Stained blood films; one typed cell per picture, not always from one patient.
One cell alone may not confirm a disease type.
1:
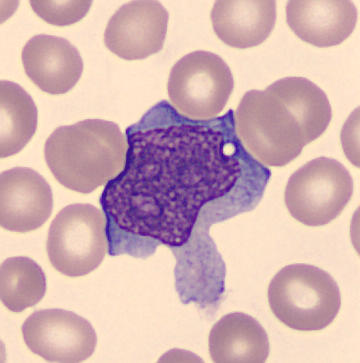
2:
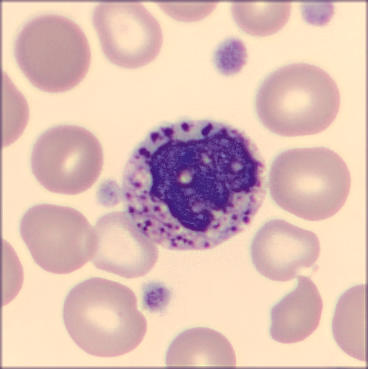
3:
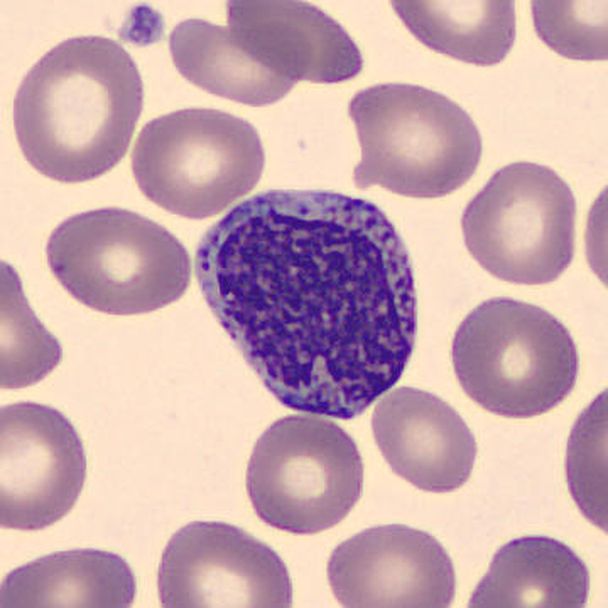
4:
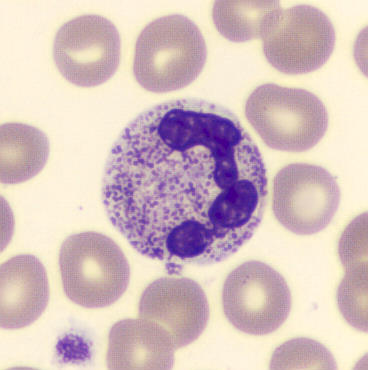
1: hyperbasophilic/activated lymphocyte
2: basophil
3: metamyelocyte
4: neutrophil